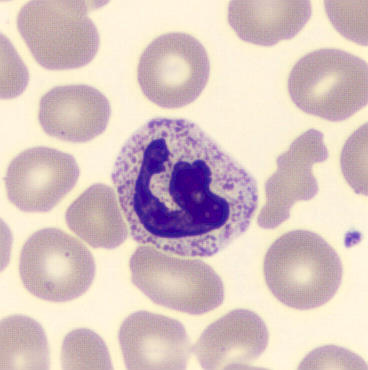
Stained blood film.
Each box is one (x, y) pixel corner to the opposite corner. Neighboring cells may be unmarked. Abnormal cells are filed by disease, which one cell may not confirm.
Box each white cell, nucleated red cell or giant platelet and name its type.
Neutrophil: (109, 115) to (259, 262)